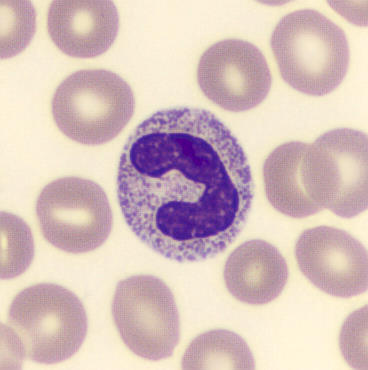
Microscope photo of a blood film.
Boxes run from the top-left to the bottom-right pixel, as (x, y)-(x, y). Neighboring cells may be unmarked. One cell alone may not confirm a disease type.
Neutrophil: (114, 103)-(255, 262)